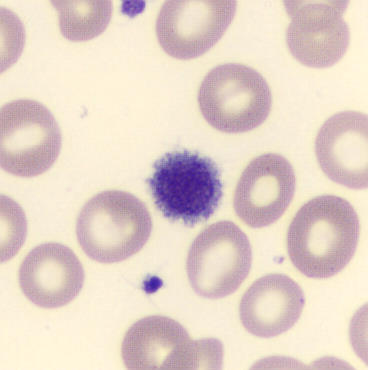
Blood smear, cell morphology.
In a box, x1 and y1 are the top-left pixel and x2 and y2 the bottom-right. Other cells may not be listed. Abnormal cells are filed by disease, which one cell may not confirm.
Giant platelet: x1=144 y1=147 x2=226 y2=227